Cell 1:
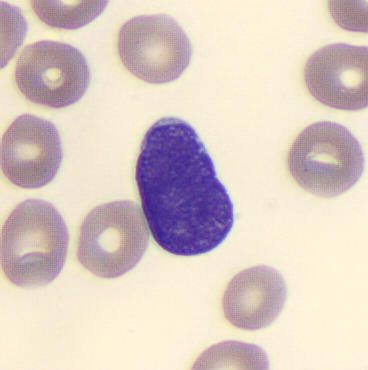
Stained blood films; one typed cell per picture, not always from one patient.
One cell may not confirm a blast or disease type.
Undifferentiated blast.
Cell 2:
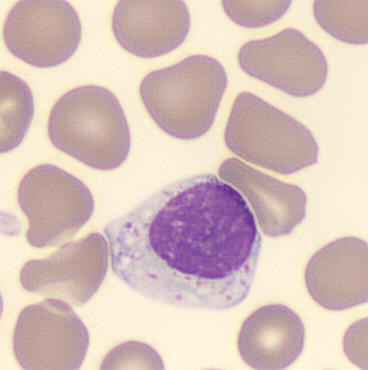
Large granular lymphocyte.
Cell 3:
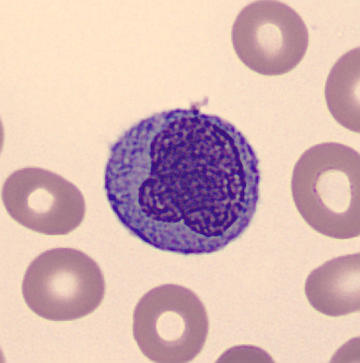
Monoblast.